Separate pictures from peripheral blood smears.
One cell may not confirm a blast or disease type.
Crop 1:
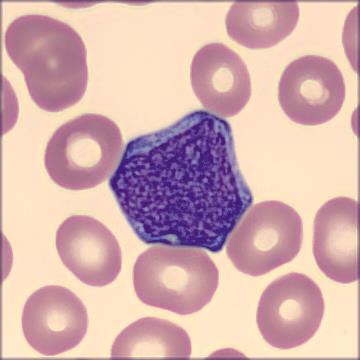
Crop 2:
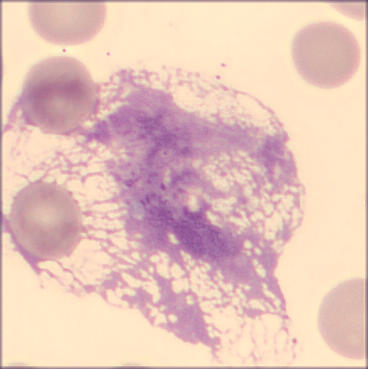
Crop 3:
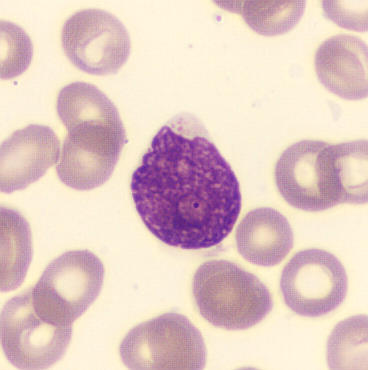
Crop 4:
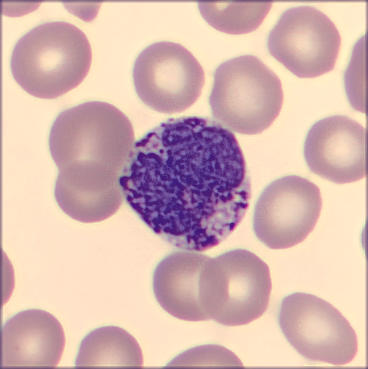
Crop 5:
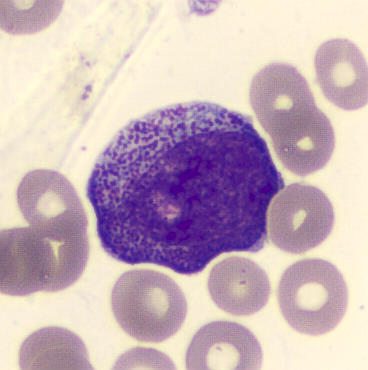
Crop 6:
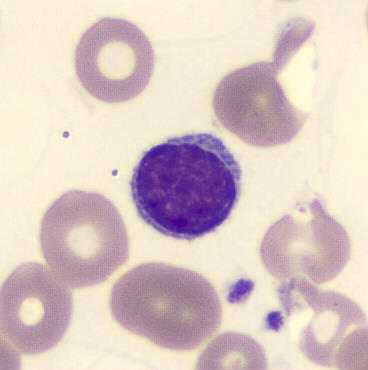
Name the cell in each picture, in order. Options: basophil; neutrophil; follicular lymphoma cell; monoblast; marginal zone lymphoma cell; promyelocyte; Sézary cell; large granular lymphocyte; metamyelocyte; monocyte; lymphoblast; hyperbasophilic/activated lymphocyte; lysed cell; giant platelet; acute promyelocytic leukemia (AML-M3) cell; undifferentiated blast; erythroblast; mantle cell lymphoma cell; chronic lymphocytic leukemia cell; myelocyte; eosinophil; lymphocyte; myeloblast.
Crop 1: undifferentiated blast
Crop 2: lysed cell
Crop 3: lymphoblast
Crop 4: basophil
Crop 5: promyelocyte
Crop 6: lymphocyte